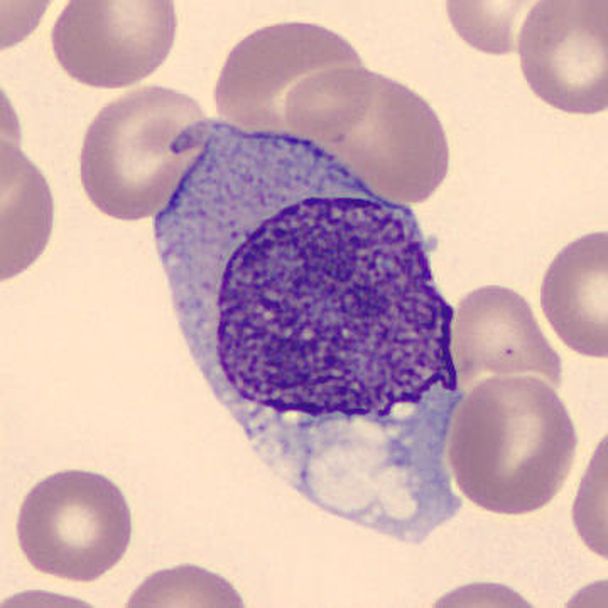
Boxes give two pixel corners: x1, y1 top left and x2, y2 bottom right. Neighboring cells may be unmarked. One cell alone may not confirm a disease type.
Stained blood film.
Monoblast: x1=156 y1=108 x2=461 y2=546